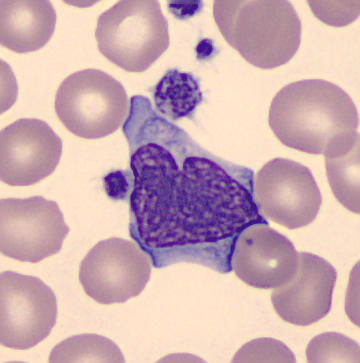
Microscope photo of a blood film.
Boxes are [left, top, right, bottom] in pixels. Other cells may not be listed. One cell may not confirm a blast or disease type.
[125, 106, 262, 276]: hyperbasophilic/activated lymphocyte